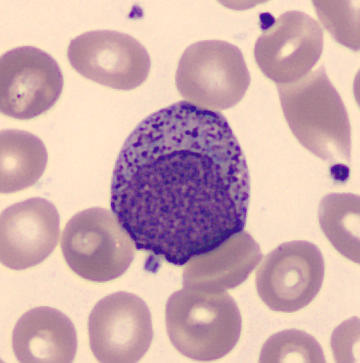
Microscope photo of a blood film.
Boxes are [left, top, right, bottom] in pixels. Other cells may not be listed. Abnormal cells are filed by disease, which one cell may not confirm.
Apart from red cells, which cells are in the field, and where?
Myelocyte: [107, 102, 253, 267]